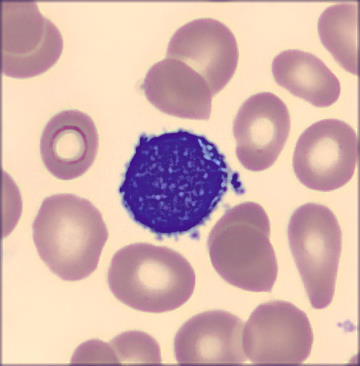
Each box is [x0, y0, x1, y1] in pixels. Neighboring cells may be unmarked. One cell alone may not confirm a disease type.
Stained blood film.
Lymphocyte: [117, 126, 230, 238]